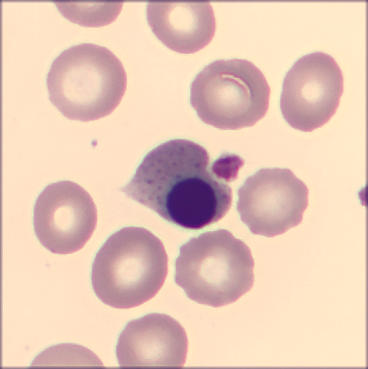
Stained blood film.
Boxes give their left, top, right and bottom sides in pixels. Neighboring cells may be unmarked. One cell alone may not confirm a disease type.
left=124, top=137, right=232, bottom=230: erythroblast